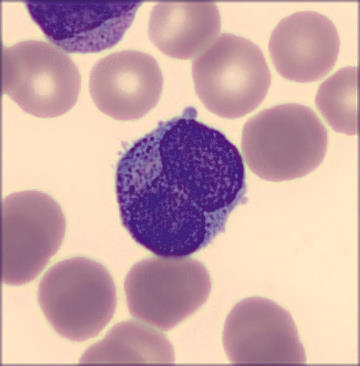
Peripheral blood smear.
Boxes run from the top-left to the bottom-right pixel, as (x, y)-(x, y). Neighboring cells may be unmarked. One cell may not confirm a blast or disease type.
Acute promyelocytic leukemia (AML-M3) cell: (113, 105)-(247, 259)